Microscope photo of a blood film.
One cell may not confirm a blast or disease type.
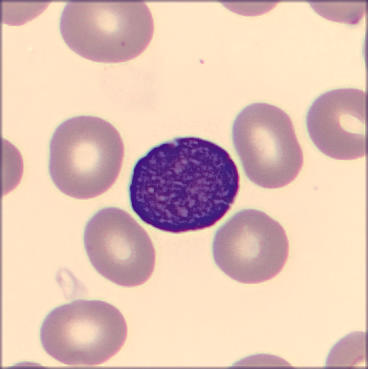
Lymphoblast.